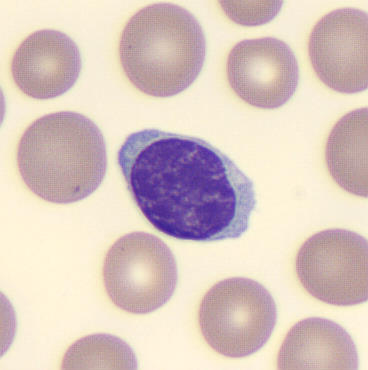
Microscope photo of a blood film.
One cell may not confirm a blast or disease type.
This is a chronic lymphocytic leukemia cell.